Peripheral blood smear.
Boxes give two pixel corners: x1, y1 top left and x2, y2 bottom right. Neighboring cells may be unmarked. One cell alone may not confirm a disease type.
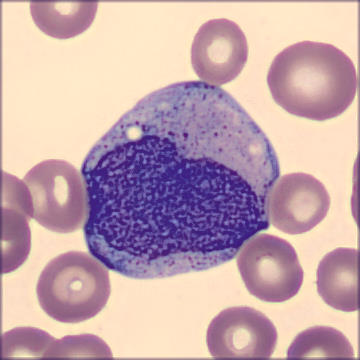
Acute promyelocytic leukemia (AML-M3) cell: x1=78 y1=78 x2=278 y2=284